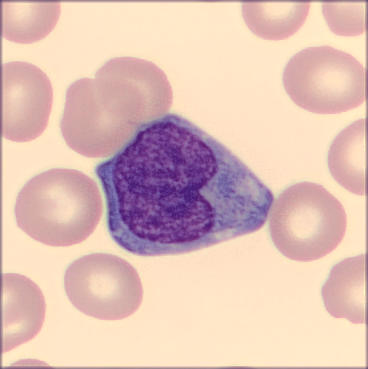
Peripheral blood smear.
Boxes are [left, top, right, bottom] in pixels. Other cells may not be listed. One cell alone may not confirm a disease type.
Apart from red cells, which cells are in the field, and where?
Hyperbasophilic/activated lymphocyte: [94, 113, 269, 260]